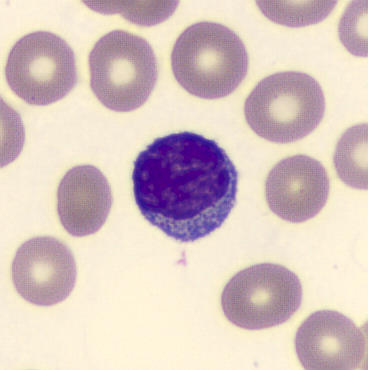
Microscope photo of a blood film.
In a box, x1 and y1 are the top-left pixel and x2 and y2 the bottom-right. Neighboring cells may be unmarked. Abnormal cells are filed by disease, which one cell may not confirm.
Lymphocyte: x1=129 y1=127 x2=241 y2=243